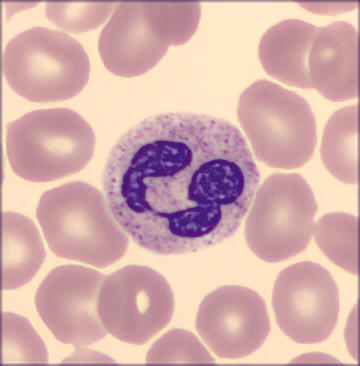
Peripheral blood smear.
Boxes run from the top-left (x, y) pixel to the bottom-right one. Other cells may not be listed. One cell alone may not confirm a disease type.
Neutrophil: (101, 107) to (258, 257)